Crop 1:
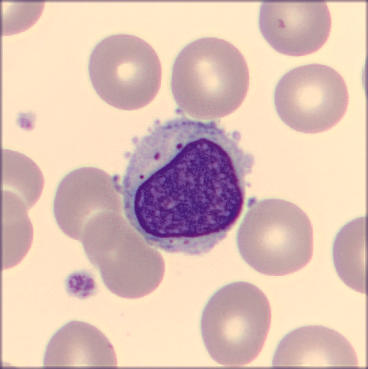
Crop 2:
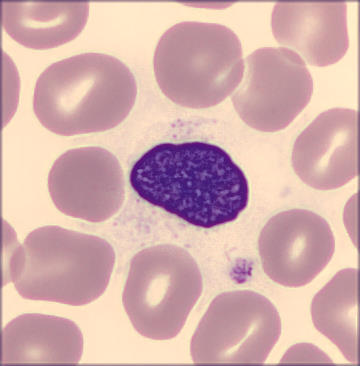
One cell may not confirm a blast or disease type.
Stained blood films; one typed cell per picture, not always from one patient.
Crop 1: large granular lymphocyte
Crop 2: lysed cell